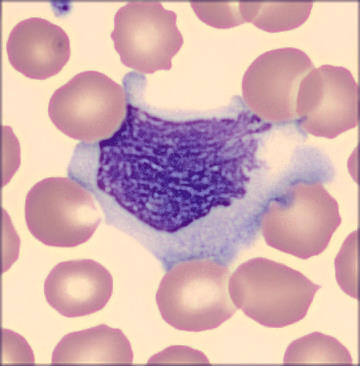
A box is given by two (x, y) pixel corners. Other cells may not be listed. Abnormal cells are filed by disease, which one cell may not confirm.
Peripheral blood smear.
Marginal zone lymphoma cell: (75, 96)-(270, 276)